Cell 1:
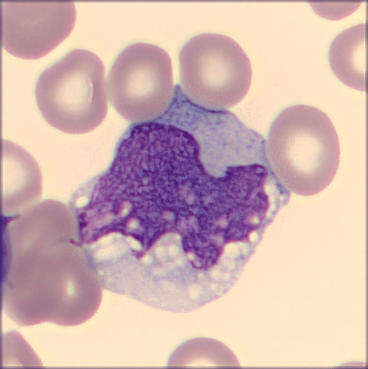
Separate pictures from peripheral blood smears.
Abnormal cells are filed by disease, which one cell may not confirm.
Monoblast.
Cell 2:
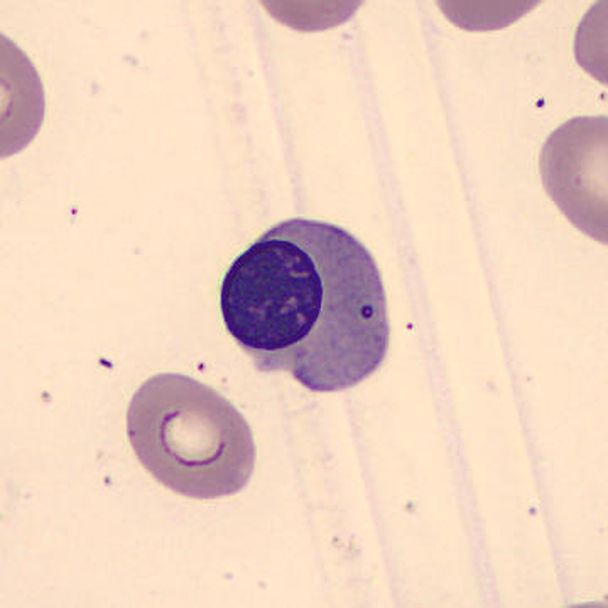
Erythroblast.
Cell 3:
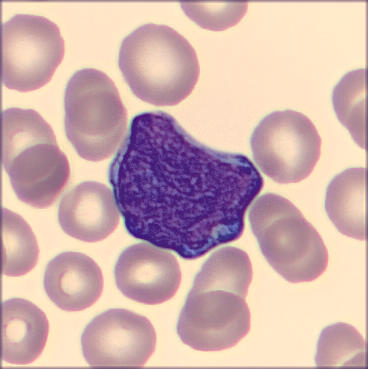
Lymphoblast.